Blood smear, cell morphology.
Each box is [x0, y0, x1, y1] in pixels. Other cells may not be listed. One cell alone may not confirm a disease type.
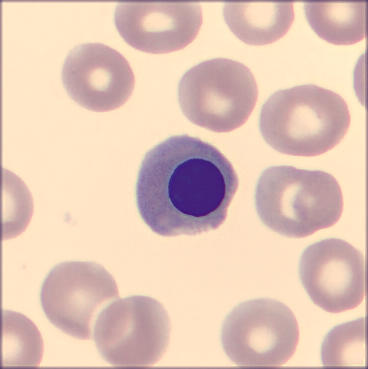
[134, 134, 238, 238]: erythroblast